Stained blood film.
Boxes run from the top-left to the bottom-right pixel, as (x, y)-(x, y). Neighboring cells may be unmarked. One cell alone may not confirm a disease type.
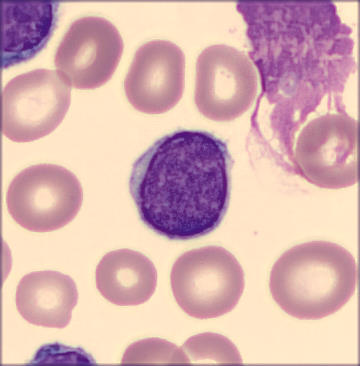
Chronic lymphocytic leukemia cell: (127, 126)-(235, 240)